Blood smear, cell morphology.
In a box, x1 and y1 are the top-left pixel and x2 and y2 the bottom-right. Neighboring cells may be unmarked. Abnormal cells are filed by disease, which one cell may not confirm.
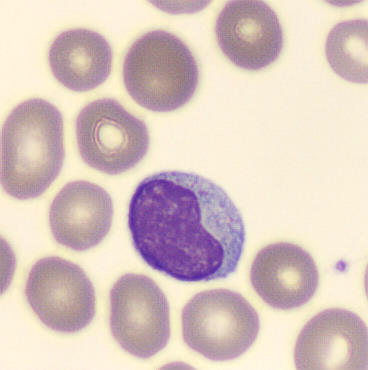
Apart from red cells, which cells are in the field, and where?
Large granular lymphocyte: x1=125 y1=166 x2=248 y2=286